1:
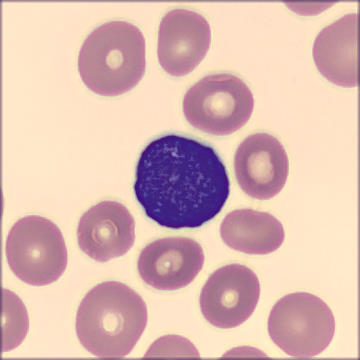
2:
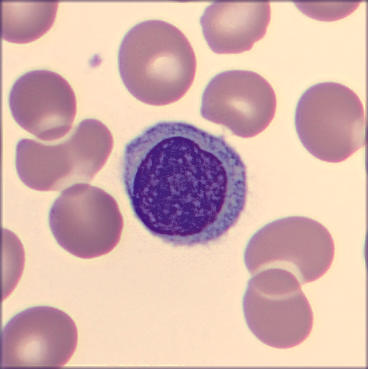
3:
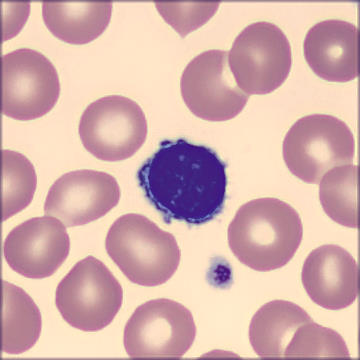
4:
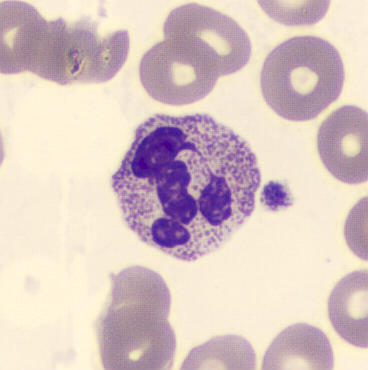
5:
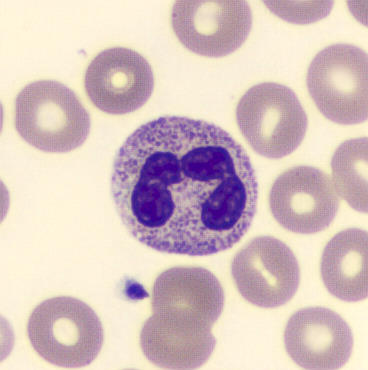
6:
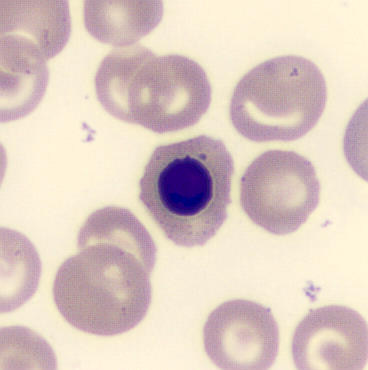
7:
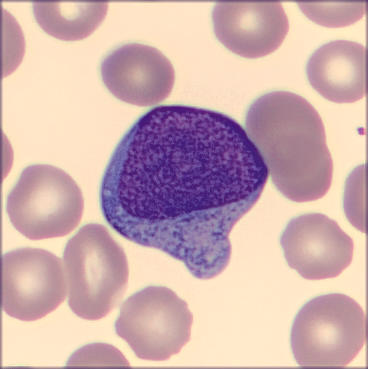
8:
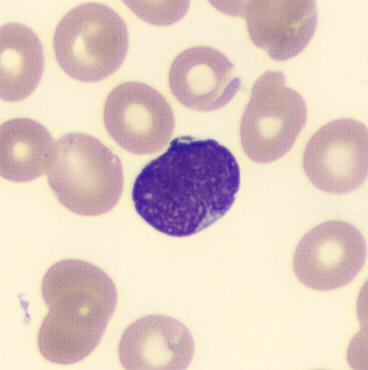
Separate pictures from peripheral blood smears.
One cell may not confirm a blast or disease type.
1: lymphoblast
2: lymphocyte
3: chronic lymphocytic leukemia cell
4: neutrophil
5: neutrophil
6: erythroblast
7: myeloblast
8: mantle cell lymphoma cell